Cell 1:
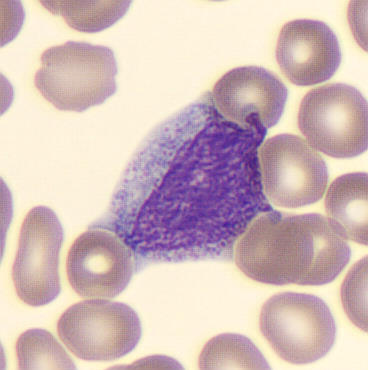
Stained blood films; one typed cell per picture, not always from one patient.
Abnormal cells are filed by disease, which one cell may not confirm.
Myelocyte.
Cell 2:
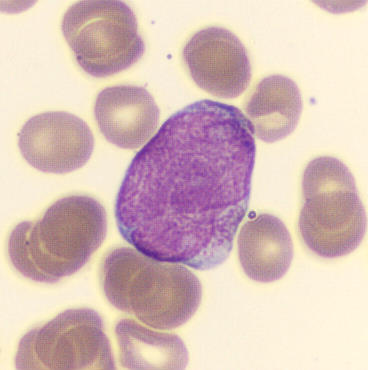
Acute promyelocytic leukemia (AML-M3) cell.
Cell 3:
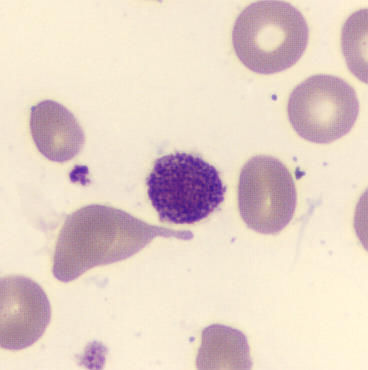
Giant platelet.
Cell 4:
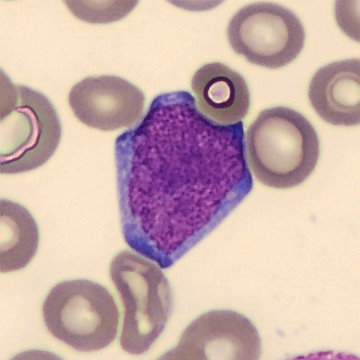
Undifferentiated blast.
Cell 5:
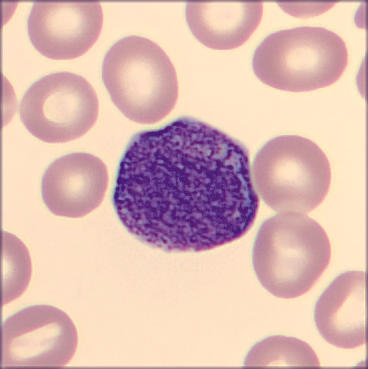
Myelocyte.
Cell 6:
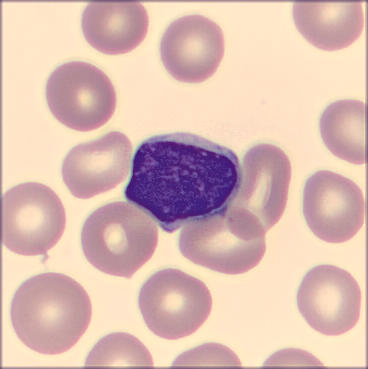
Chronic lymphocytic leukemia cell.
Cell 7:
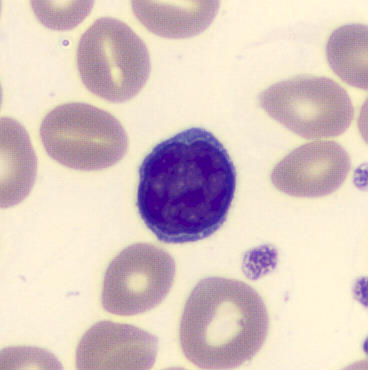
Lymphocyte.
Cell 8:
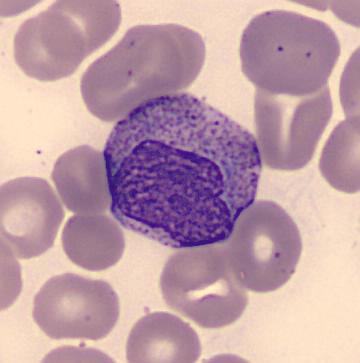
Promyelocyte.